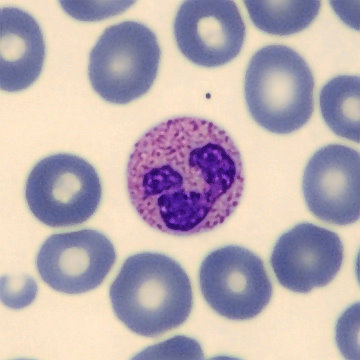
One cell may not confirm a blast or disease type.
Blood smear, cell morphology.
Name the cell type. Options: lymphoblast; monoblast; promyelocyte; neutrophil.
This is a neutrophil.